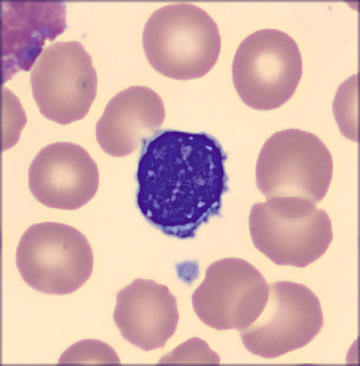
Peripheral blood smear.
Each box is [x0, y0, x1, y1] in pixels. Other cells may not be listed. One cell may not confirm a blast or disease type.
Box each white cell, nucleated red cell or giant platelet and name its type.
Follicular lymphoma cell: [132, 126, 229, 239]